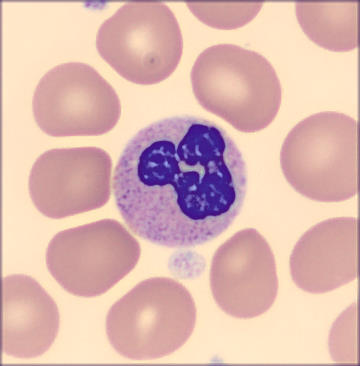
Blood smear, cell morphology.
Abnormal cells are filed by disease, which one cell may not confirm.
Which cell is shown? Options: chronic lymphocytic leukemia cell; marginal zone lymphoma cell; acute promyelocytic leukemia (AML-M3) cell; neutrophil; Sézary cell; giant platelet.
This is a neutrophil.